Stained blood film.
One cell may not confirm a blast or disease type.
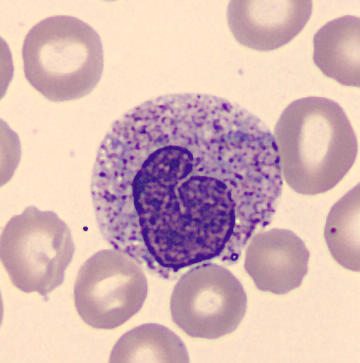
This is a metamyelocyte.